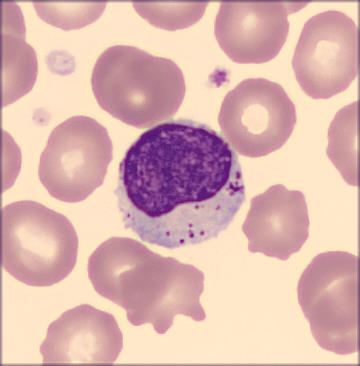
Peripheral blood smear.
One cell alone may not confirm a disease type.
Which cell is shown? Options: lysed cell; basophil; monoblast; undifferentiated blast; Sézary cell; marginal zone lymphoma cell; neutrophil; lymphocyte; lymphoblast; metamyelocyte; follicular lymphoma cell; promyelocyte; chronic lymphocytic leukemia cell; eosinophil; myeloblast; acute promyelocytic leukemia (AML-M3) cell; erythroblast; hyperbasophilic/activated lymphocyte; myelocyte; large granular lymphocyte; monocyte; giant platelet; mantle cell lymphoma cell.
Large granular lymphocyte.